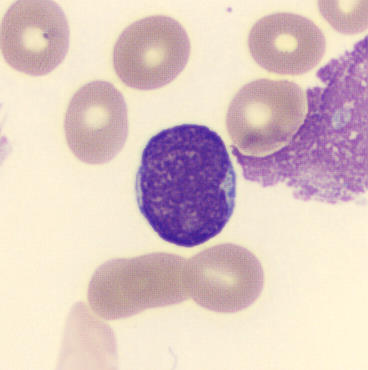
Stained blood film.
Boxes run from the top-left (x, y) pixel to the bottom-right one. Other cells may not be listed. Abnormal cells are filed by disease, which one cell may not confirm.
(132, 120) to (239, 248): mantle cell lymphoma cell
(258, 31) to (368, 185): lysed cell